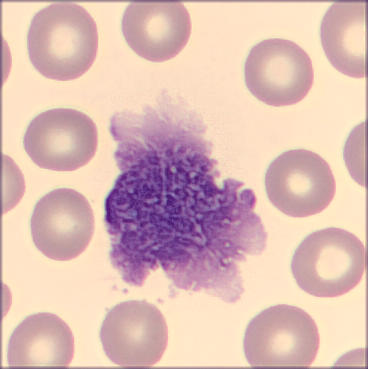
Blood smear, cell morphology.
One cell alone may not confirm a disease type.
Lysed cell.